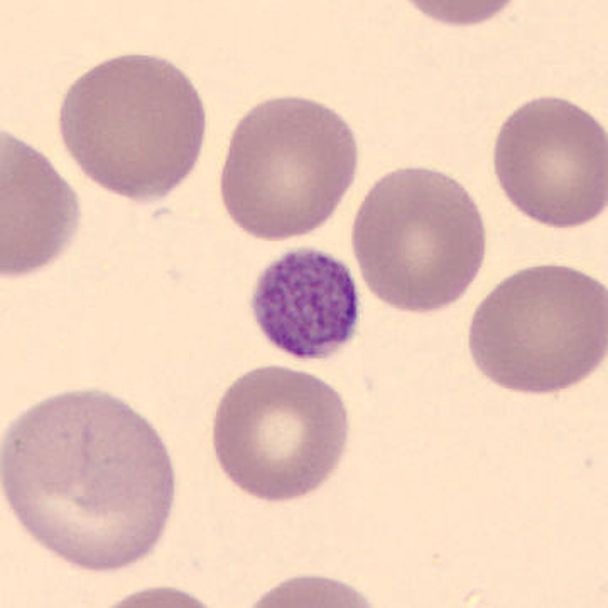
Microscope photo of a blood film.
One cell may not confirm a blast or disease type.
Giant platelet.